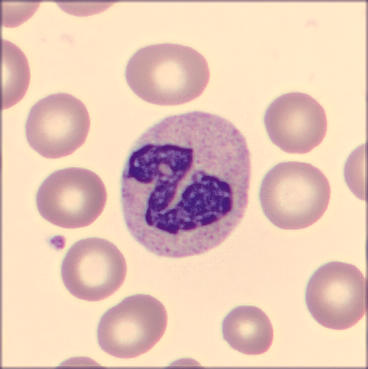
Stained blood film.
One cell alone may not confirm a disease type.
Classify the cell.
This is a neutrophil.